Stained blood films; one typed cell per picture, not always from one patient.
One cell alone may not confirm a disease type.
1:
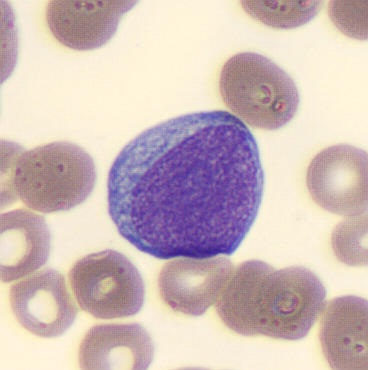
Undifferentiated blast.
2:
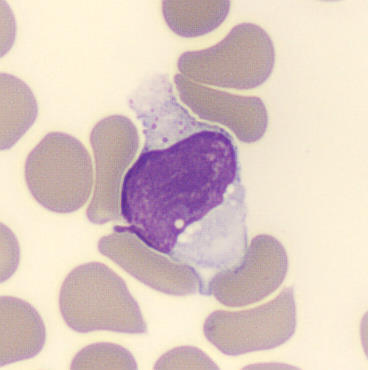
Large granular lymphocyte.